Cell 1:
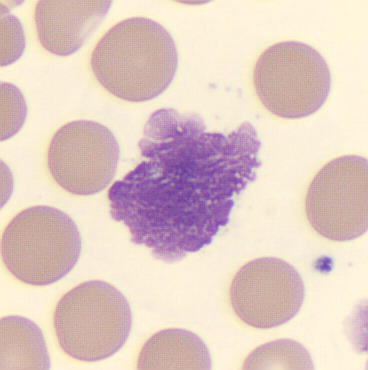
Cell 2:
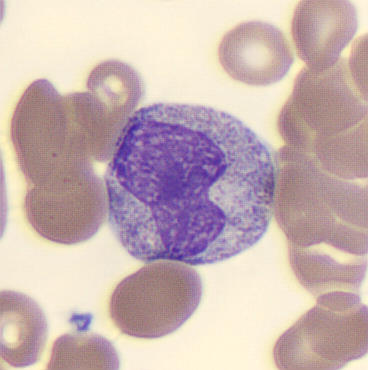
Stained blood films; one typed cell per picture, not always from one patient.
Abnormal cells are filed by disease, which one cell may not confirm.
Cell 1: lysed cell
Cell 2: metamyelocyte